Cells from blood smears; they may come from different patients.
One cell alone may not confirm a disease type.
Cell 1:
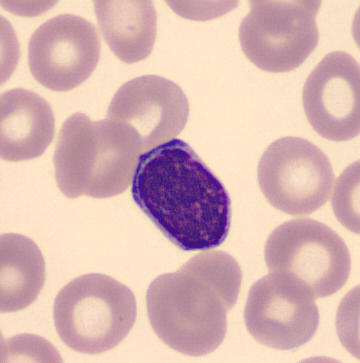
Chronic lymphocytic leukemia cell.
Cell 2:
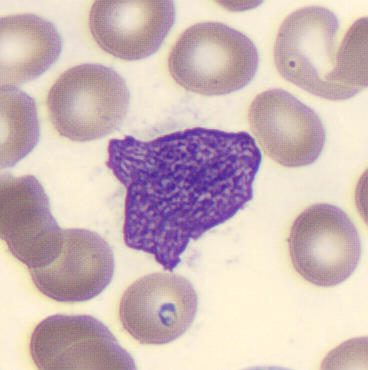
Lysed cell.